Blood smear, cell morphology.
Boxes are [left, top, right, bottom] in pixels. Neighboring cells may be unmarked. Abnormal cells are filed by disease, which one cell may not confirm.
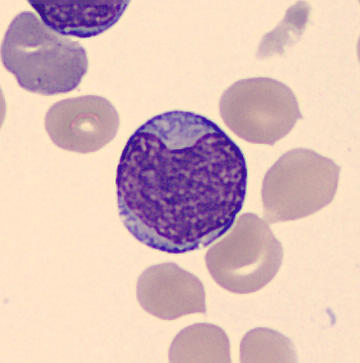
Lymphoblast: [112, 106, 249, 254]